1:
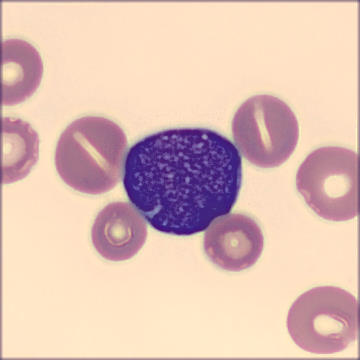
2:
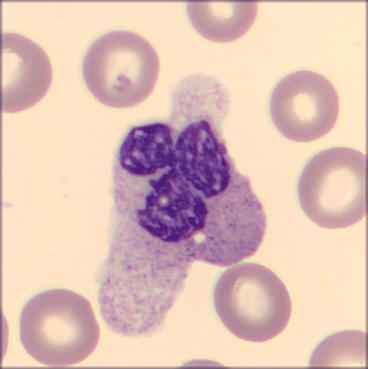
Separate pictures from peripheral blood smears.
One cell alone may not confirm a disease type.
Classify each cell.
1: lymphoblast
2: neutrophil